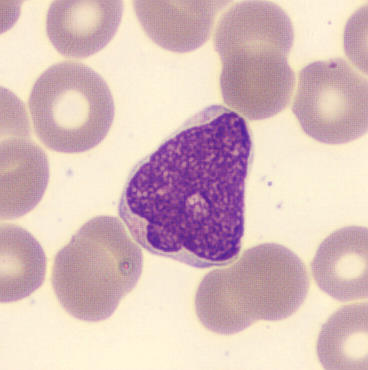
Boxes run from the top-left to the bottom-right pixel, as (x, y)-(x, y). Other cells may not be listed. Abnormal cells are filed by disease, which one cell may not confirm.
Peripheral blood smear.
Myeloblast or undifferentiated blast (labeled differently on repeated readings): (118, 103)-(258, 270)